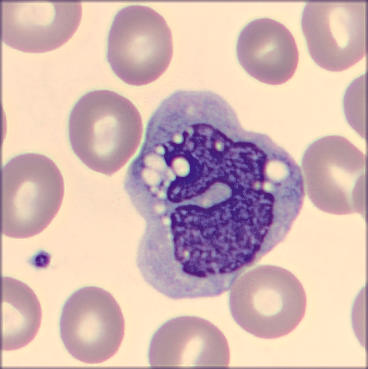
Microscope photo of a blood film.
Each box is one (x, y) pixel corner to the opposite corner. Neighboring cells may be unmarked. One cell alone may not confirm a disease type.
Monocyte: (124, 86) to (304, 301)